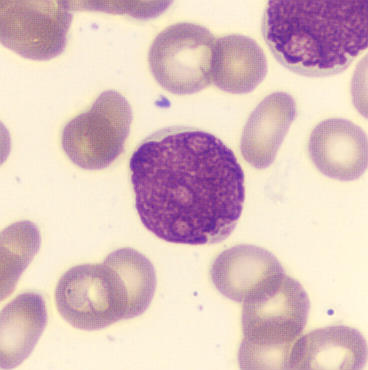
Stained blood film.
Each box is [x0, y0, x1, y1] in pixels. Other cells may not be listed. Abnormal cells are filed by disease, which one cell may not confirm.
Lymphoblast: [127, 122, 248, 249]
Lymphoblast: [261, 2, 368, 69]